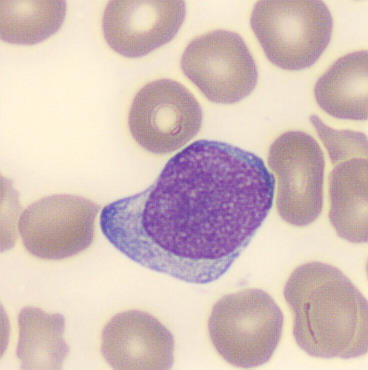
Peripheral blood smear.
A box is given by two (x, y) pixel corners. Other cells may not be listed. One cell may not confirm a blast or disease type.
(97, 135)-(278, 287): undifferentiated blast